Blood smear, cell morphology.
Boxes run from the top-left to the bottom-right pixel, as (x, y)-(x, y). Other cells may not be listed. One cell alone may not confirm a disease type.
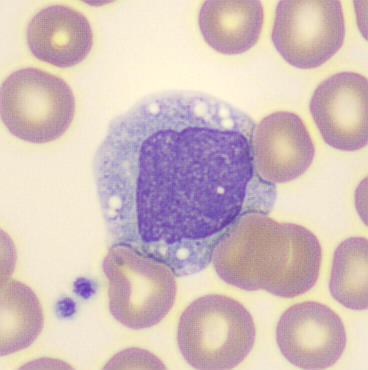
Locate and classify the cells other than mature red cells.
Monocyte: (91, 85)-(269, 281)